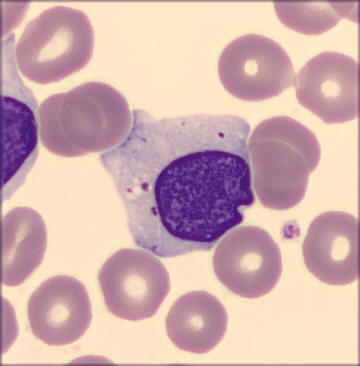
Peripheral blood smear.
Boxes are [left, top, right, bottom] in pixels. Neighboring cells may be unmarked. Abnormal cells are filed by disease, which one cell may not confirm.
Large granular lymphocyte: [0, 64, 39, 208]
Large granular lymphocyte: [99, 110, 252, 260]